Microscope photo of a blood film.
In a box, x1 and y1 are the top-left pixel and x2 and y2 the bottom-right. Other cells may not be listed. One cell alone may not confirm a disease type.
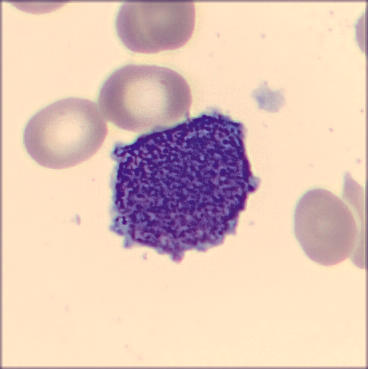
Acute promyelocytic leukemia (AML-M3) cell: x1=105 y1=110 x2=256 y2=262